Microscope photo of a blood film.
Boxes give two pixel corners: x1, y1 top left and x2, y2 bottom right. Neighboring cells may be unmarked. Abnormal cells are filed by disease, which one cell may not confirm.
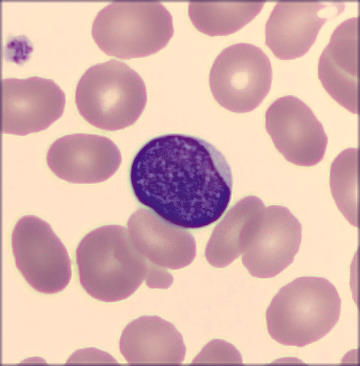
Lymphoblast: x1=127 y1=132 x2=234 y2=228